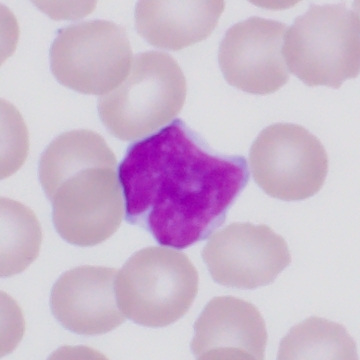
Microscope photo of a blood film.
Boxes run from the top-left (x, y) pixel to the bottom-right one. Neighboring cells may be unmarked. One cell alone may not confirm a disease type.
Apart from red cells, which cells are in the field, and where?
Follicular lymphoma cell: (118, 116) to (249, 249)